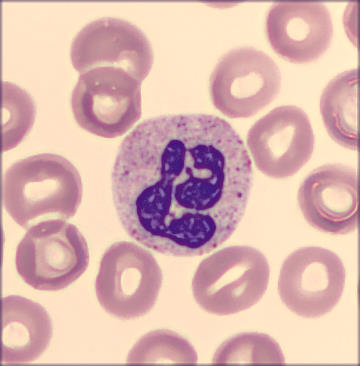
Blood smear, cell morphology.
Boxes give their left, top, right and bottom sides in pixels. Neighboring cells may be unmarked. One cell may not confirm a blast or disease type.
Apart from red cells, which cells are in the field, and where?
Neutrophil: left=109, top=112, right=253, bottom=260